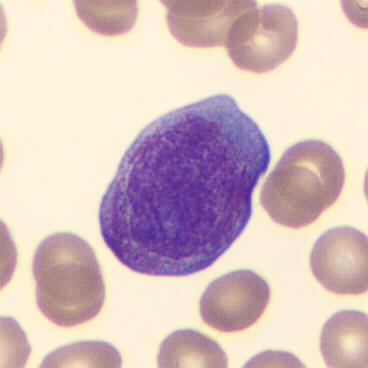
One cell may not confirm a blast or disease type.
Peripheral blood smear.
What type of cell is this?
Acute promyelocytic leukemia (AML-M3) cell.